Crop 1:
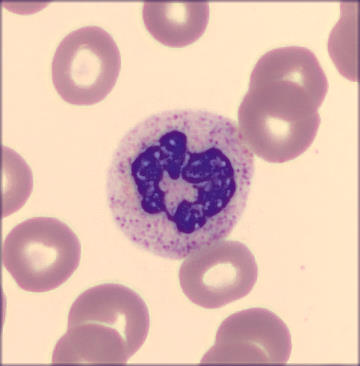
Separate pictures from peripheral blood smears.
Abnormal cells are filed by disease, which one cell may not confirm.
Neutrophil.
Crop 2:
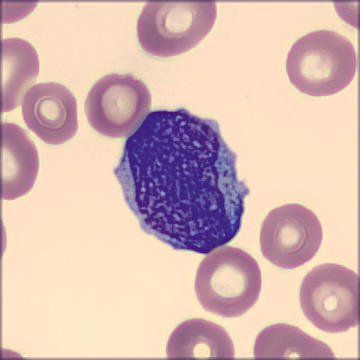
Undifferentiated blast.